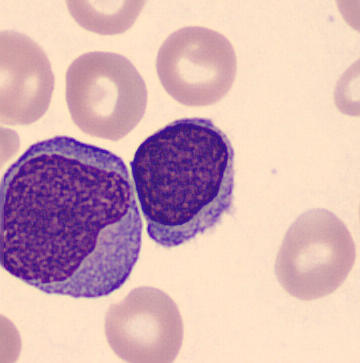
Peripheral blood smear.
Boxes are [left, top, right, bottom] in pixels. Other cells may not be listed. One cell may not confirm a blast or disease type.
Marginal zone lymphoma cell: [0, 136, 144, 299]
Marginal zone lymphoma cell: [128, 115, 236, 246]